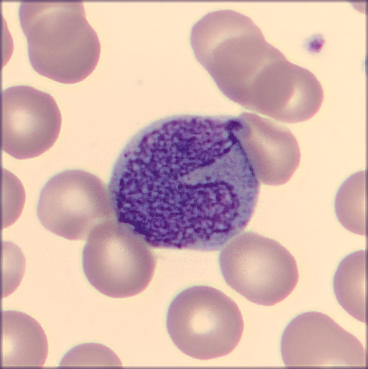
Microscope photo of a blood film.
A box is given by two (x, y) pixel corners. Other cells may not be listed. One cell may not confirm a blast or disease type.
Monocyte: (106, 111)-(260, 252)